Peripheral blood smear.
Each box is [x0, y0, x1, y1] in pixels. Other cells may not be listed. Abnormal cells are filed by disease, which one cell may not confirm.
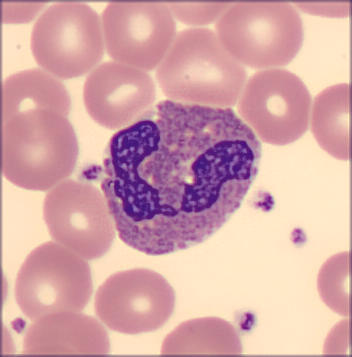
Eosinophil: [101, 98, 262, 256]